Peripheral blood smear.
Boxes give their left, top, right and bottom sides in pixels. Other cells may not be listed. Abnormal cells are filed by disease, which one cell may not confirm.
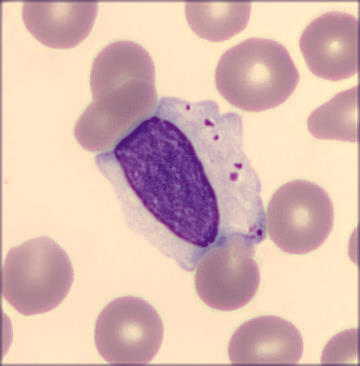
Large granular lymphocyte: left=95, top=97, right=241, bottom=275